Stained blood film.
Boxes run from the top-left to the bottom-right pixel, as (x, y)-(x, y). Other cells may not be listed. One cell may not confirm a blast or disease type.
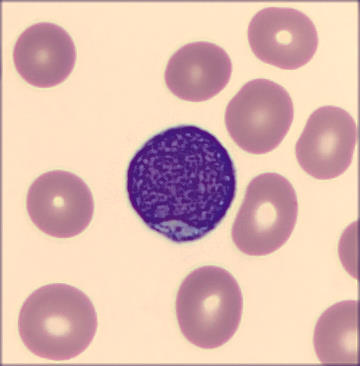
(124, 122)-(237, 244): lymphoblast